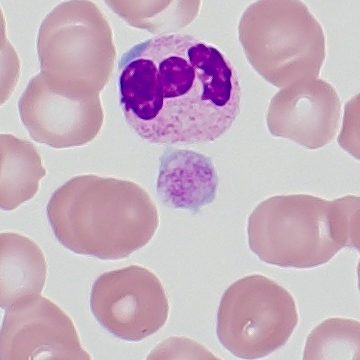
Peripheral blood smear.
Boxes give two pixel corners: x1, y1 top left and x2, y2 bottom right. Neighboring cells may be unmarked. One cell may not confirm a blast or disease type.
x1=158 y1=139 x2=285 y2=258: giant platelet